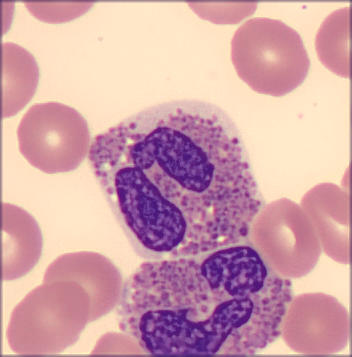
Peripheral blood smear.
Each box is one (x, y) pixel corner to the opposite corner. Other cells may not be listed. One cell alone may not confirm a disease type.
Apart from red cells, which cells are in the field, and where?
Eosinophil: (89, 97) to (258, 264)
Eosinophil: (115, 235) to (292, 356)